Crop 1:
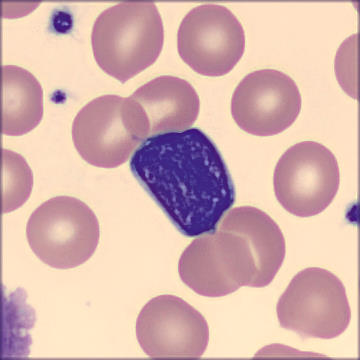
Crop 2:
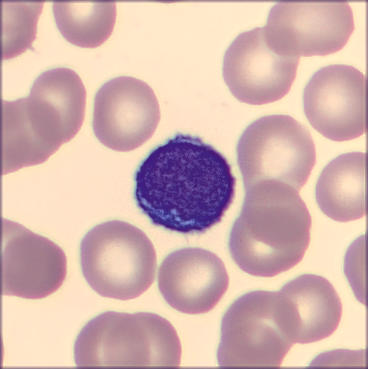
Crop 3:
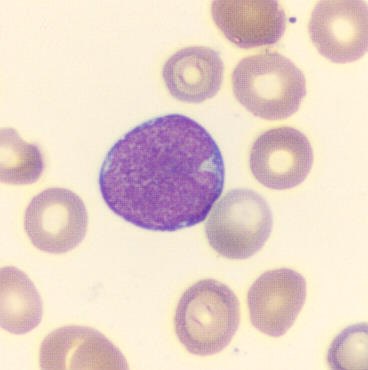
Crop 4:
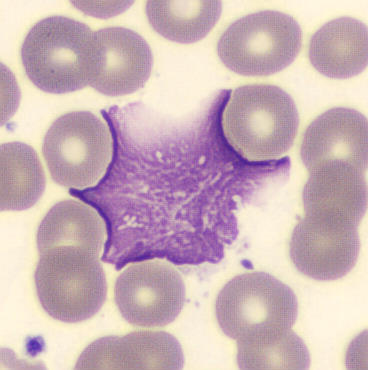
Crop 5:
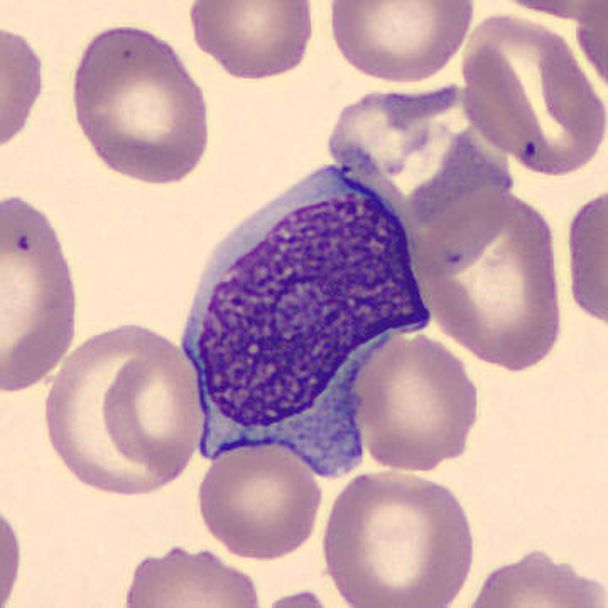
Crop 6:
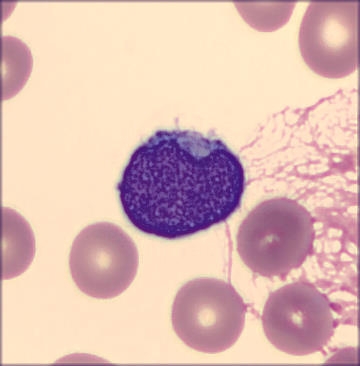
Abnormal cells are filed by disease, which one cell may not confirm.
Cells from blood smears; they may come from different patients.
Crop 1: chronic lymphocytic leukemia cell
Crop 2: lymphocyte
Crop 3: lymphoblast
Crop 4: lysed cell
Crop 5: myeloblast
Crop 6: lymphoblast